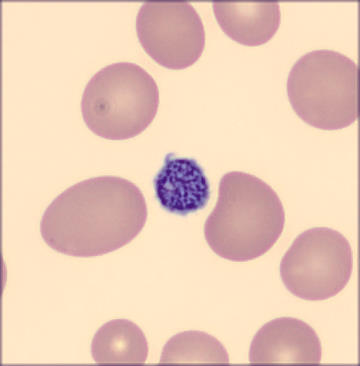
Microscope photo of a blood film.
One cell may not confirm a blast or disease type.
Giant platelet.